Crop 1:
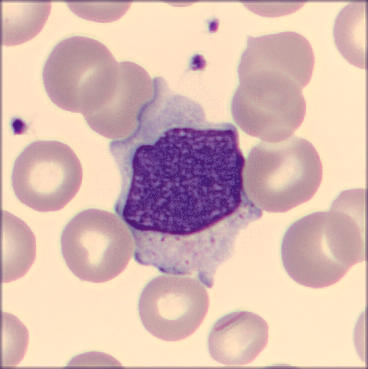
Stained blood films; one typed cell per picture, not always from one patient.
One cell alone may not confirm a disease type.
Large granular lymphocyte.
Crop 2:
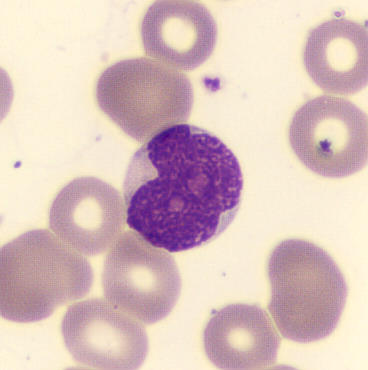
Myeloblast.
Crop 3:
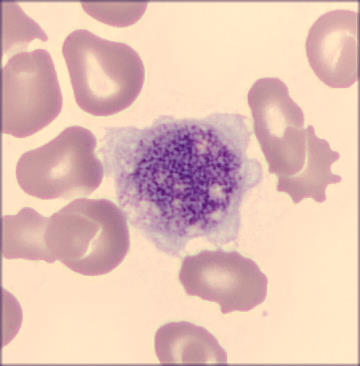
Giant platelet.
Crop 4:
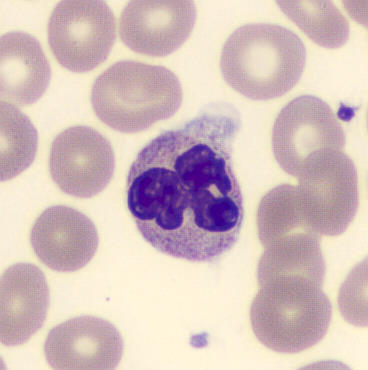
Neutrophil.